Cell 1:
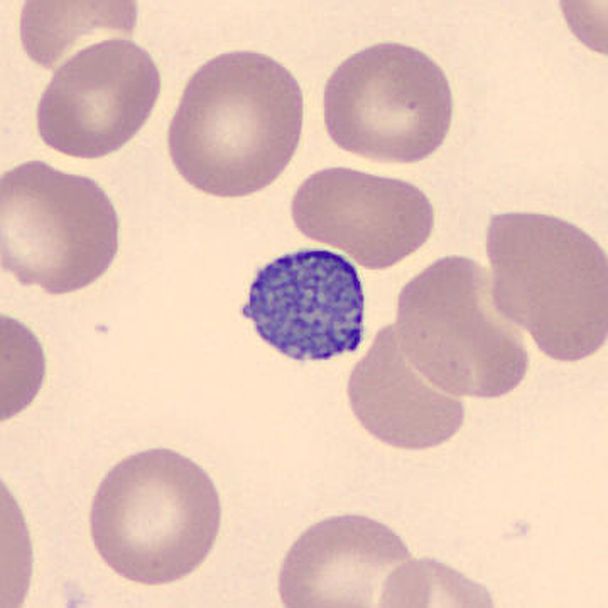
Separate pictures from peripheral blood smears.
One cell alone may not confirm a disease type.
Giant platelet.
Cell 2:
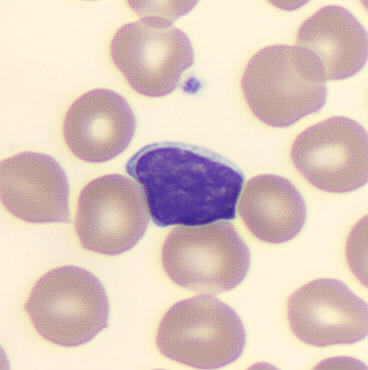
Chronic lymphocytic leukemia cell.
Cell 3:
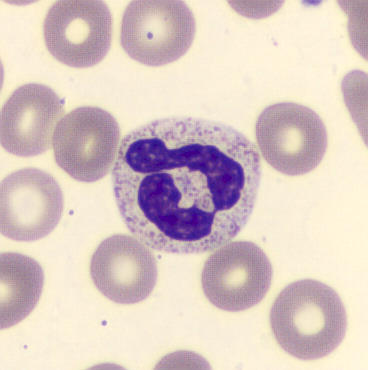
Neutrophil.
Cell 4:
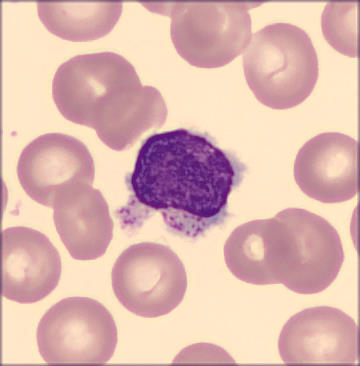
Large granular lymphocyte.
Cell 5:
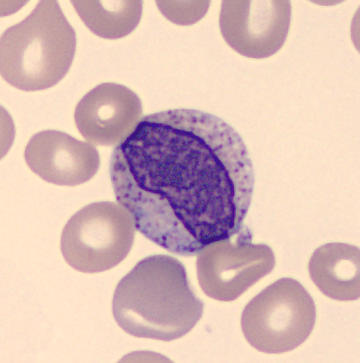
Myelocyte.
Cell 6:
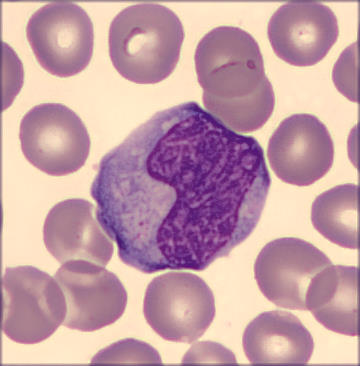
Hyperbasophilic/activated lymphocyte.